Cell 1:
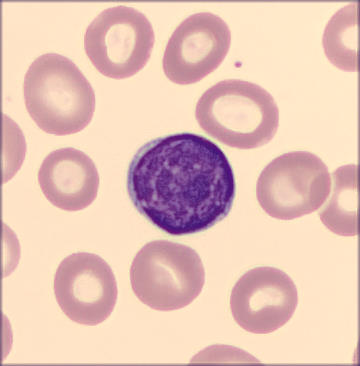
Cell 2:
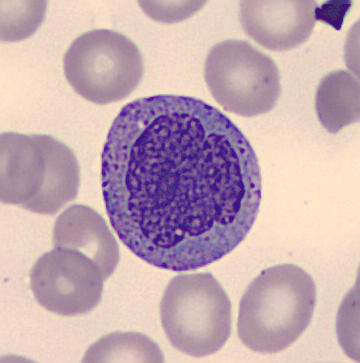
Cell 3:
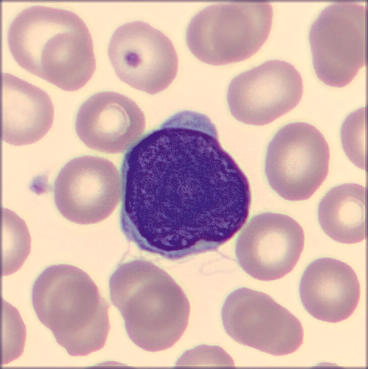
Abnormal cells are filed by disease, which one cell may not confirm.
Stained blood films; one typed cell per picture, not always from one patient.
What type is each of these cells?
Cell 1: chronic lymphocytic leukemia cell
Cell 2: monoblast
Cell 3: Sézary cell